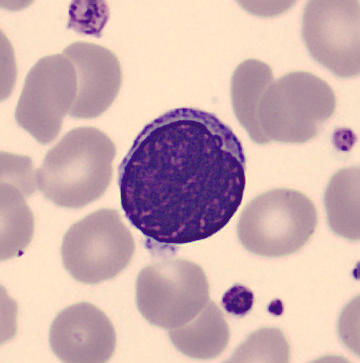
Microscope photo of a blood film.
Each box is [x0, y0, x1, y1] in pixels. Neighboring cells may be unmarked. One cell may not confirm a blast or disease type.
[116, 103, 248, 250]: Sézary cell